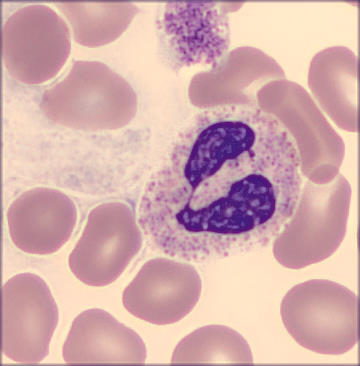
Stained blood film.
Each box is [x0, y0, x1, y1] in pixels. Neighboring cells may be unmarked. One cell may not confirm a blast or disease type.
[139, 104, 300, 262]: neutrophil